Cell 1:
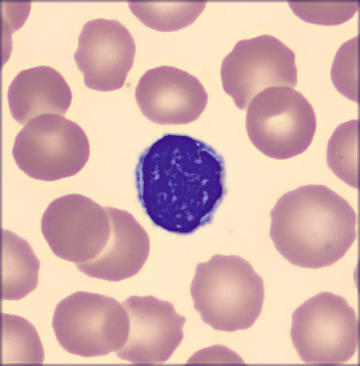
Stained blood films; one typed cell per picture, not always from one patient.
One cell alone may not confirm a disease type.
Follicular lymphoma cell.
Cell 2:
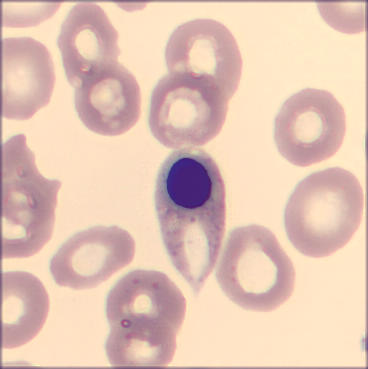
Erythroblast.